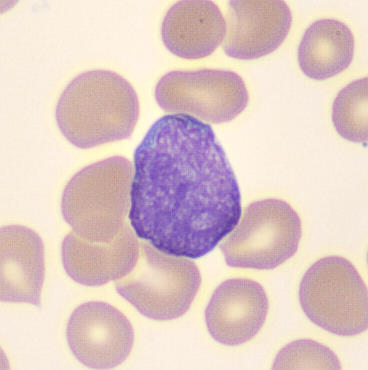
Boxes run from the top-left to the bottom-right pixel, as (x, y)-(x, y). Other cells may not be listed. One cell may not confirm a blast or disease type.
Peripheral blood smear.
(125, 111)-(245, 262): undifferentiated blast